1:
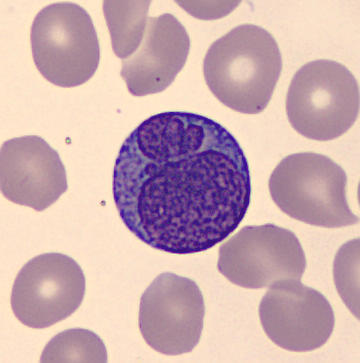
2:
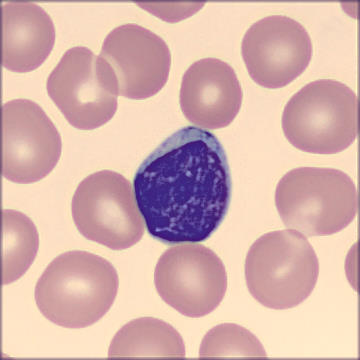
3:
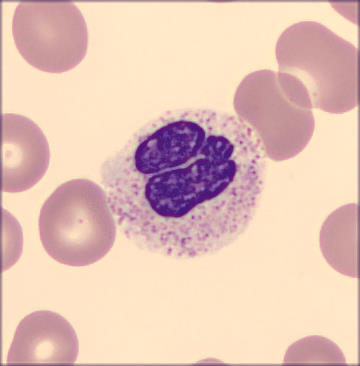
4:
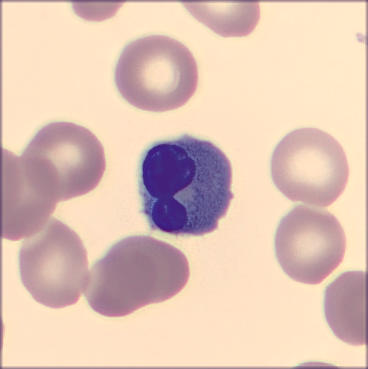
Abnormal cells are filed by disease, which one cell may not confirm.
Stained blood films; one typed cell per picture, not always from one patient.
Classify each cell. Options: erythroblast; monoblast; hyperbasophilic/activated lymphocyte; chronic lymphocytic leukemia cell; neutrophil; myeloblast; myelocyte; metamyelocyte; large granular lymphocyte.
1: myeloblast
2: chronic lymphocytic leukemia cell
3: neutrophil
4: erythroblast